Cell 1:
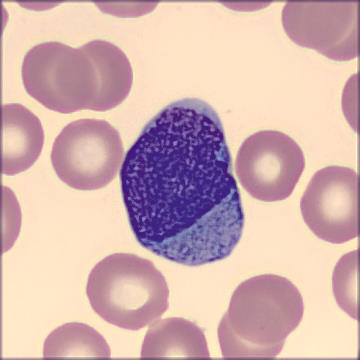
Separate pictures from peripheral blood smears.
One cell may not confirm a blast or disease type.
Myeloblast.
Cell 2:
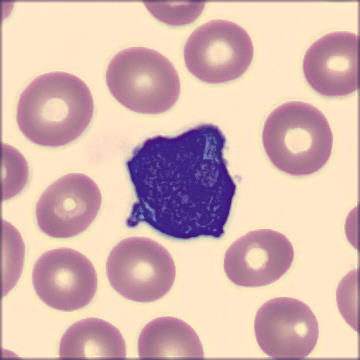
Acute promyelocytic leukemia (AML-M3) cell.
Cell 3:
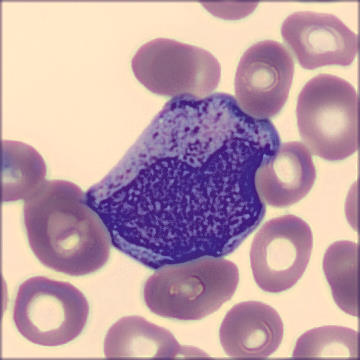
Acute promyelocytic leukemia (AML-M3) cell.
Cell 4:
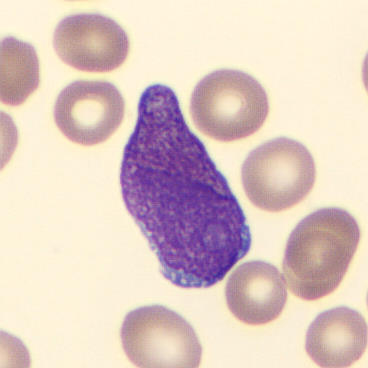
Acute promyelocytic leukemia (AML-M3) cell.